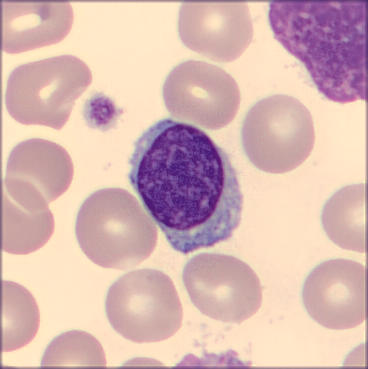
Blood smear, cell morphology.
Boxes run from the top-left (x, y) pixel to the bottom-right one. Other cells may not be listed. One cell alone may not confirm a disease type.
Chronic lymphocytic leukemia cell: (128, 117) to (243, 255)
Lysed cell: (260, 0) to (368, 95)